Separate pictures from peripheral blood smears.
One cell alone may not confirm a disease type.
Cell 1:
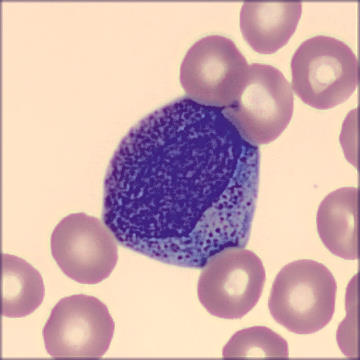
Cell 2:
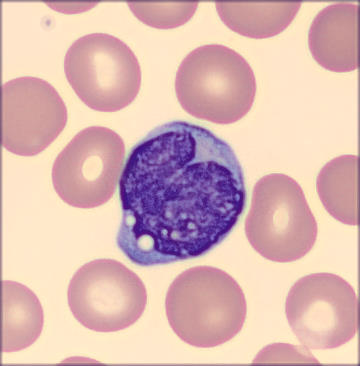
Cell 1: promyelocyte
Cell 2: follicular lymphoma cell